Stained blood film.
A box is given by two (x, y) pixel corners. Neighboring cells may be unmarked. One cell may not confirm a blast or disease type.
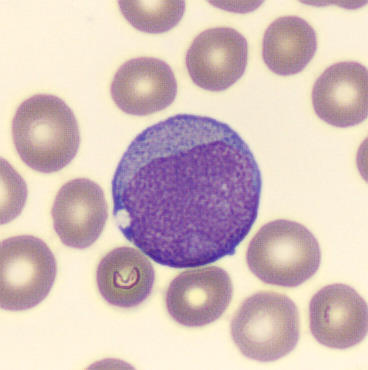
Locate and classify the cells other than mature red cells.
Undifferentiated blast: (108, 112)-(266, 268)